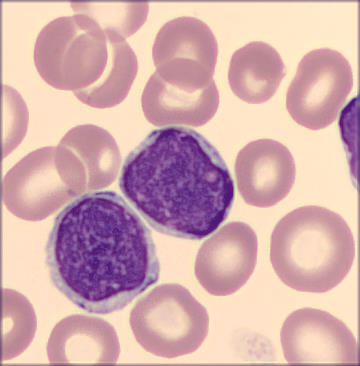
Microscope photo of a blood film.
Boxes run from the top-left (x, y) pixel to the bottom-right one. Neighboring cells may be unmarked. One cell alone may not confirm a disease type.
Chronic lymphocytic leukemia cell: (46, 192) to (159, 314)
Chronic lymphocytic leukemia cell: (120, 125) to (235, 240)